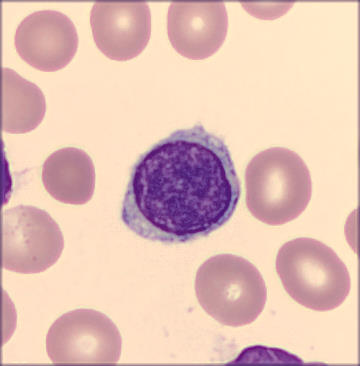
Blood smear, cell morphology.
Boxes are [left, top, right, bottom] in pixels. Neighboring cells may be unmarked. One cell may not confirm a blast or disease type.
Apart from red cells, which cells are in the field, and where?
Chronic lymphocytic leukemia cell: [0, 128, 13, 215]
Chronic lymphocytic leukemia cell: [120, 124, 240, 245]